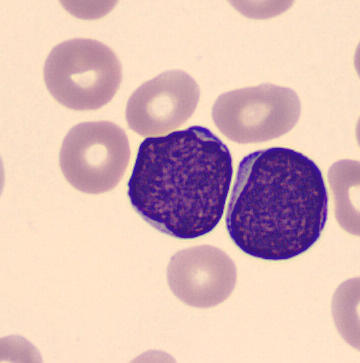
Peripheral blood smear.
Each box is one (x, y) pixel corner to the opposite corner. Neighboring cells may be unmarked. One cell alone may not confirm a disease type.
Lymphocyte: (126, 123) to (234, 239)
Lymphocyte: (225, 144) to (329, 262)